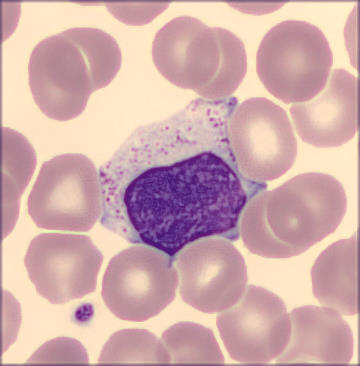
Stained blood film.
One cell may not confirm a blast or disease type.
Classified as a large granular lymphocyte.